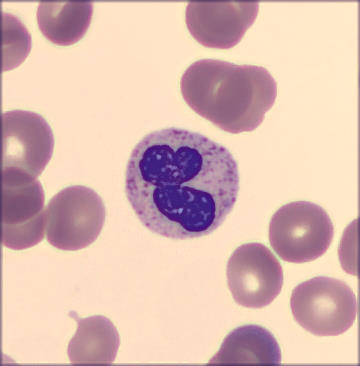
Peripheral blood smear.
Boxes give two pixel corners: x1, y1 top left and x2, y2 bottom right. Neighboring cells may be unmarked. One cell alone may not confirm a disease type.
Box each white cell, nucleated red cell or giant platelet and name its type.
Neutrophil: x1=125 y1=125 x2=239 y2=240